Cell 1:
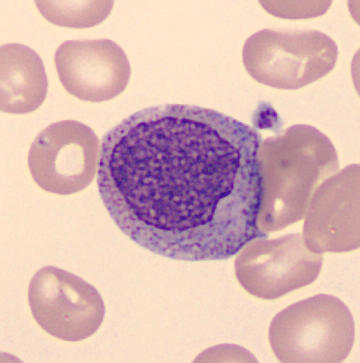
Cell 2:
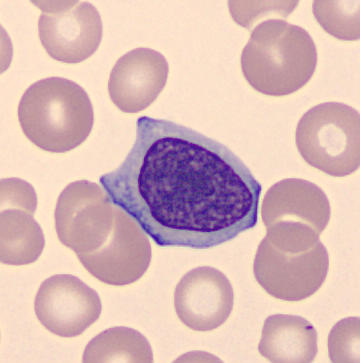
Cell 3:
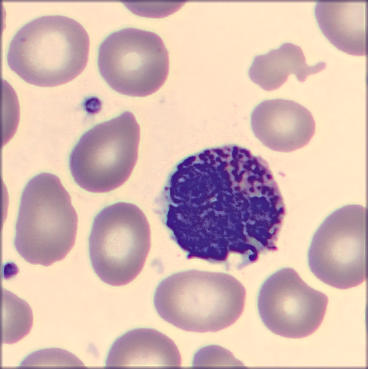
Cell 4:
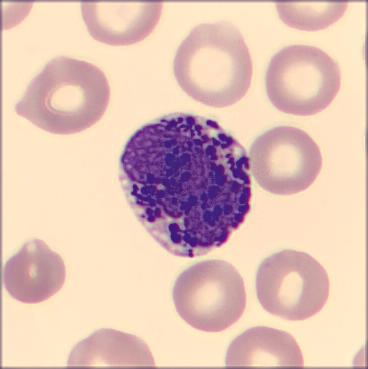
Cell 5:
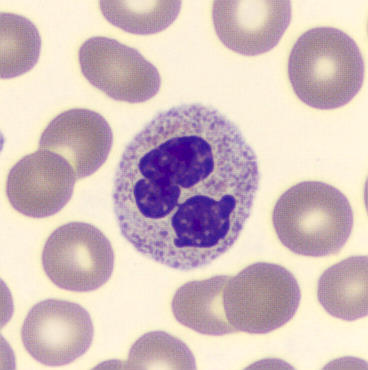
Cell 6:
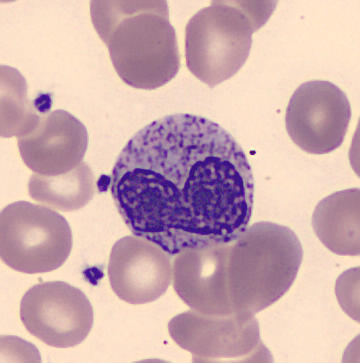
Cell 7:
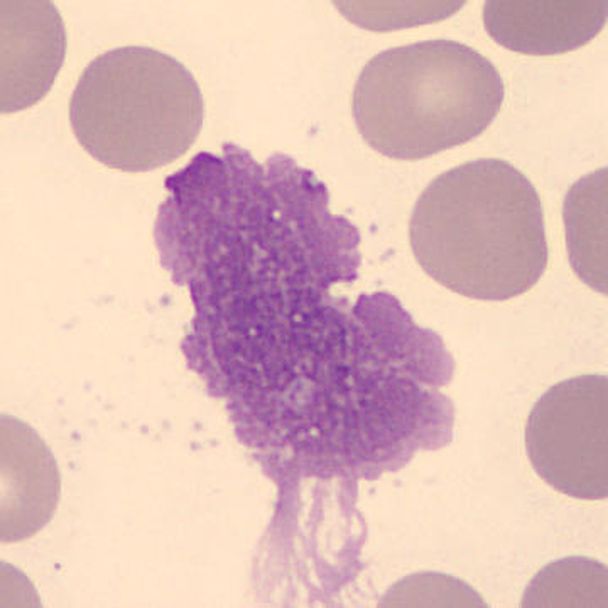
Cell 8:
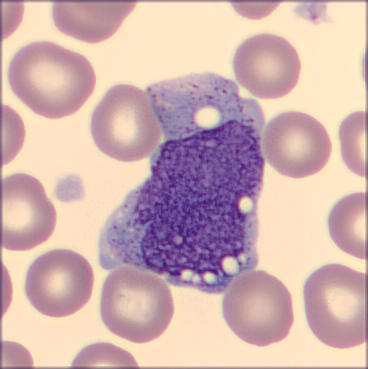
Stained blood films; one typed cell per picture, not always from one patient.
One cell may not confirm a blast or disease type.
Cell 1: myelocyte
Cell 2: hyperbasophilic/activated lymphocyte
Cell 3: basophil
Cell 4: basophil
Cell 5: neutrophil
Cell 6: metamyelocyte
Cell 7: lysed cell
Cell 8: monocyte